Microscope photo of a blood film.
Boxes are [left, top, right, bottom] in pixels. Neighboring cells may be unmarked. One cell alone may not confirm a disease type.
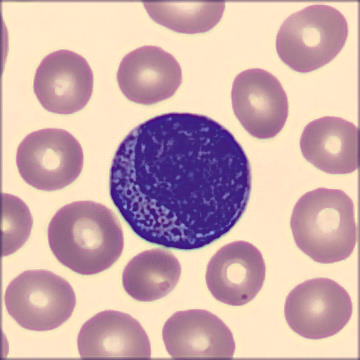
[107, 110, 253, 252]: acute promyelocytic leukemia (AML-M3) cell